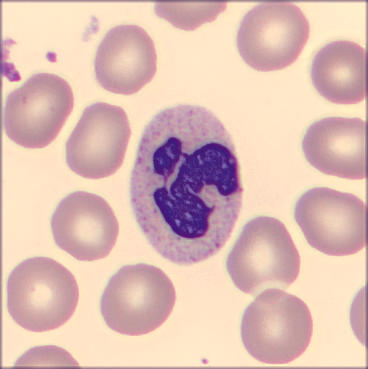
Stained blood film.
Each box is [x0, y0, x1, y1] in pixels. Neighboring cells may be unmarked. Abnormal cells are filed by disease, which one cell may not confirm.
[128, 104, 244, 265]: neutrophil